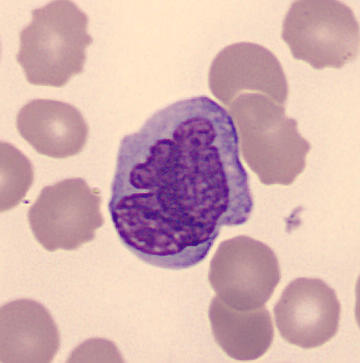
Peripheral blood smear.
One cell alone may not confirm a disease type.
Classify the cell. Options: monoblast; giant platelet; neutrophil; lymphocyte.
Monoblast.